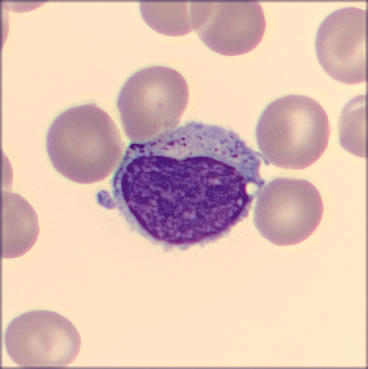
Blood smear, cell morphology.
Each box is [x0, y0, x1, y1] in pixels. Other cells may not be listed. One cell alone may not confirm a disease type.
Large granular lymphocyte: [113, 119, 263, 251]